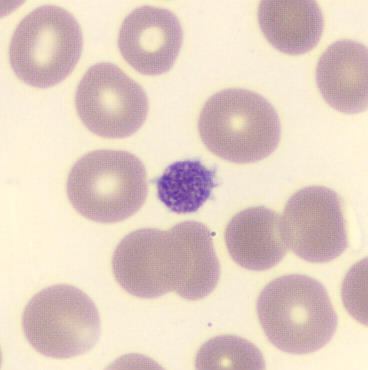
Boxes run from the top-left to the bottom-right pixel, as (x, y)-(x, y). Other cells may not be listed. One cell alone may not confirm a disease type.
Peripheral blood smear.
Giant platelet: (155, 157)-(219, 216)